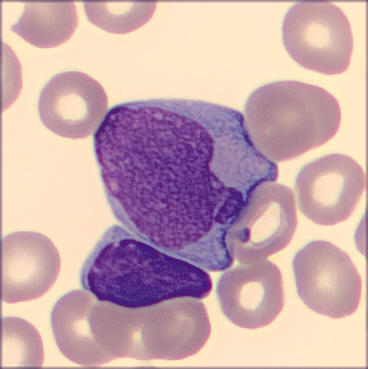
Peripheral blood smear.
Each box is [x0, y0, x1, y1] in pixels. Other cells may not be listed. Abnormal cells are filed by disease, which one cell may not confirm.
Lymphocyte: [76, 242, 212, 302]
Myeloblast: [88, 98, 269, 287]